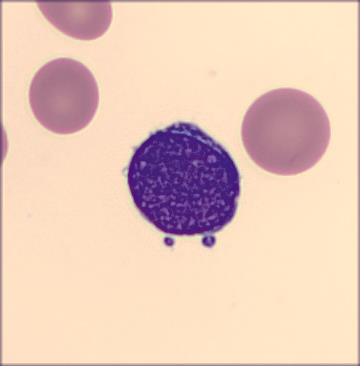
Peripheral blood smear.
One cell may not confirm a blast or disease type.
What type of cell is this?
This is a lymphoblast.